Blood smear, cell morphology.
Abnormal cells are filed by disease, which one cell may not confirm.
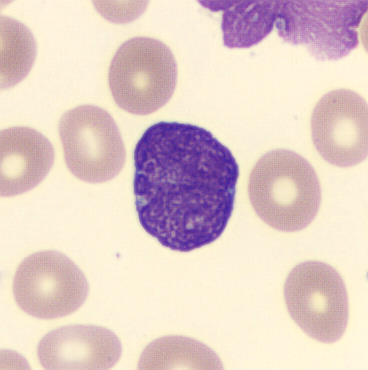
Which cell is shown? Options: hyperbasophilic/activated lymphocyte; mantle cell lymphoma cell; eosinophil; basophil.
Mantle cell lymphoma cell.